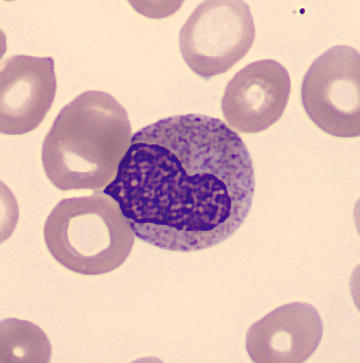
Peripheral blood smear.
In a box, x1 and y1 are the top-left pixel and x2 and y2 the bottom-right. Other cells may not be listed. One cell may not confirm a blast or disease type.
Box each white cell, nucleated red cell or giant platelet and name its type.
Metamyelocyte: x1=109 y1=112 x2=257 y2=255